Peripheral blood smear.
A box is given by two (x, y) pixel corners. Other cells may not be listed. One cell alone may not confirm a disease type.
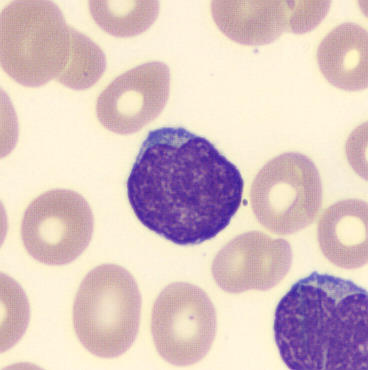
(124, 124)-(245, 248): mantle cell lymphoma cell